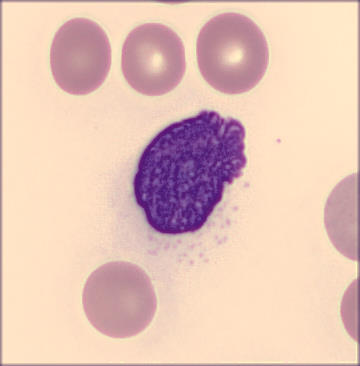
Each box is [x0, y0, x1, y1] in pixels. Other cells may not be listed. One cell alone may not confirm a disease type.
Peripheral blood smear.
Lysed cell: [130, 107, 246, 240]